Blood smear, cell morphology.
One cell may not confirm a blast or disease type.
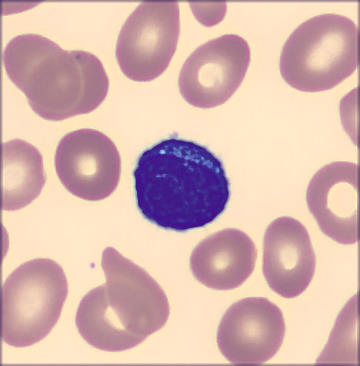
This is a lymphocyte.